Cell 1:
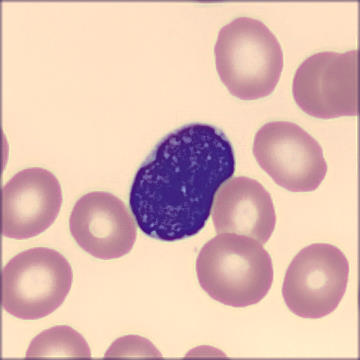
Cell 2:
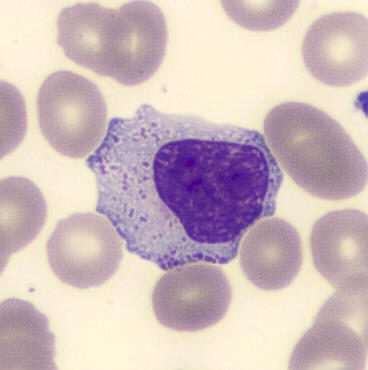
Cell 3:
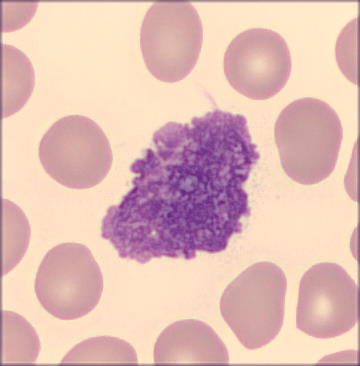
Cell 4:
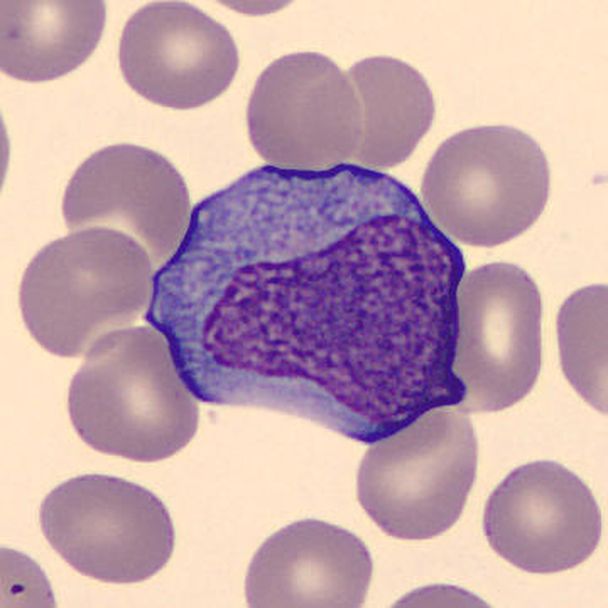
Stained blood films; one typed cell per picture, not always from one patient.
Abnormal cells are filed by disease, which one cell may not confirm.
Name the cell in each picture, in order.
Cell 1: undifferentiated blast
Cell 2: large granular lymphocyte
Cell 3: lysed cell
Cell 4: hyperbasophilic/activated lymphocyte